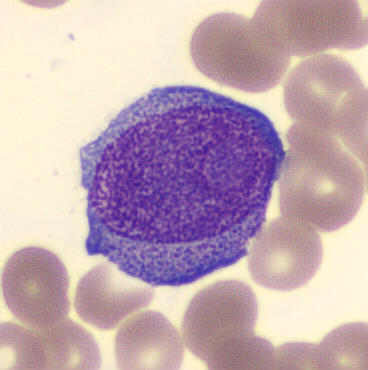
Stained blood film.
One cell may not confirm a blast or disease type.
Cell type: monoblast.